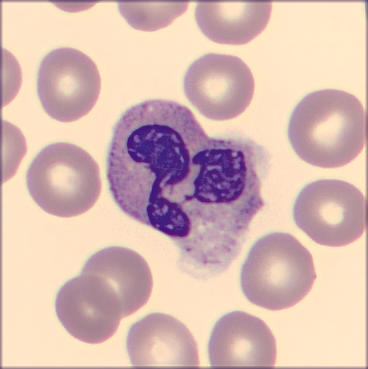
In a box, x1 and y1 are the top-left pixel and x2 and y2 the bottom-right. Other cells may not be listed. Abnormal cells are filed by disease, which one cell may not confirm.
Stained blood film.
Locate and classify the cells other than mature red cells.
Neutrophil: x1=103 y1=98 x2=263 y2=280